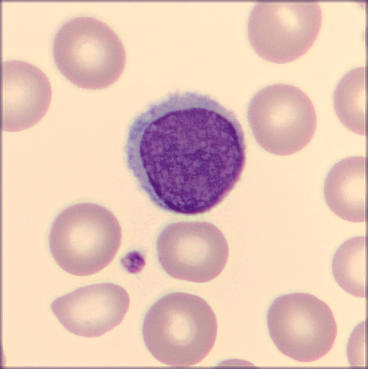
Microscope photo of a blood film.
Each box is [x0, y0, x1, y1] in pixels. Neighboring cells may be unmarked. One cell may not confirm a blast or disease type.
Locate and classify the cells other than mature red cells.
Marginal zone lymphoma cell: [123, 88, 247, 216]